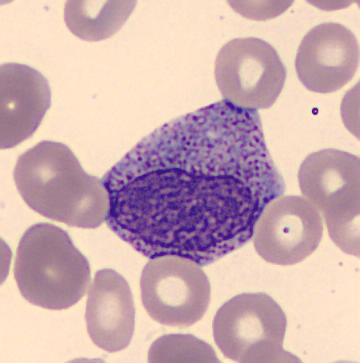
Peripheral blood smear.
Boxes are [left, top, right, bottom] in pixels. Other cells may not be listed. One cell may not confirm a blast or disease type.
[100, 98, 282, 269]: promyelocyte